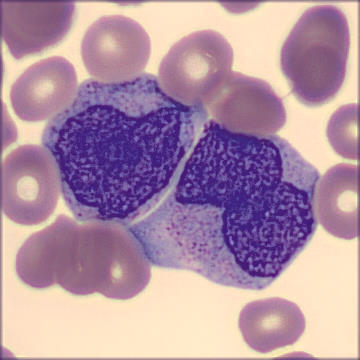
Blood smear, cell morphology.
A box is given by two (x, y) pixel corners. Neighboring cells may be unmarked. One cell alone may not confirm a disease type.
Acute promyelocytic leukemia (AML-M3) cell: (42, 74)-(200, 222)
Acute promyelocytic leukemia (AML-M3) cell: (158, 126)-(317, 308)